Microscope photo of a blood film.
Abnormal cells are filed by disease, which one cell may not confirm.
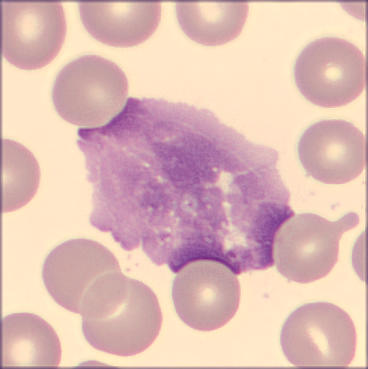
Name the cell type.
Lysed cell.